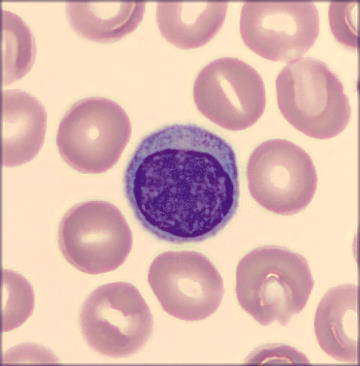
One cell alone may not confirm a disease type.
Peripheral blood smear.
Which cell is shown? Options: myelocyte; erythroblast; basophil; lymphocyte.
Lymphocyte.